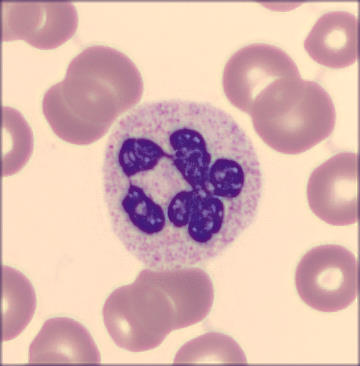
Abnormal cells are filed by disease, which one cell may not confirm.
Blood smear, cell morphology.
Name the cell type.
This is a neutrophil.